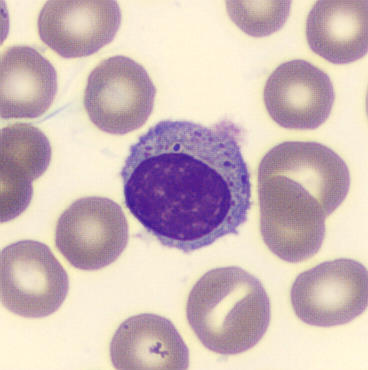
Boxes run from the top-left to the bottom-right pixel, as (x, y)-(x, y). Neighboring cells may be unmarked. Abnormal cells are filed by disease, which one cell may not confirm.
Stained blood film.
Large granular lymphocyte: (119, 116)-(255, 256)